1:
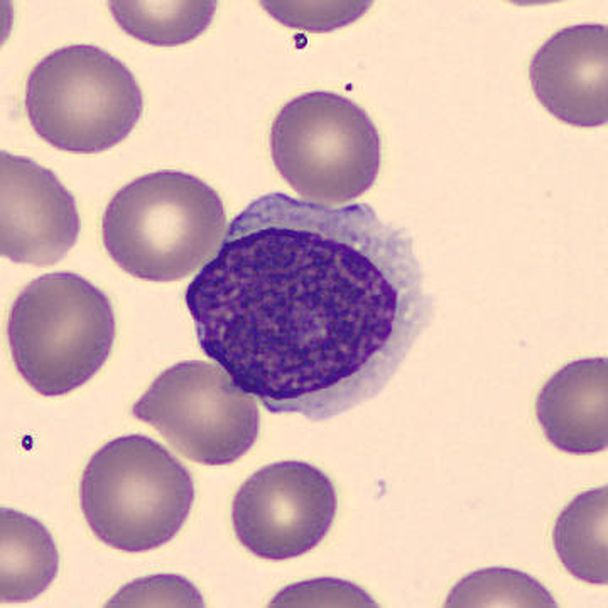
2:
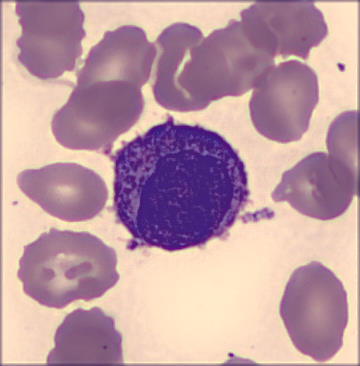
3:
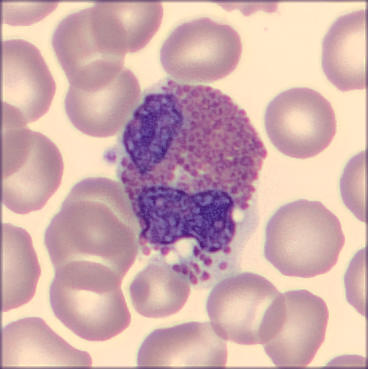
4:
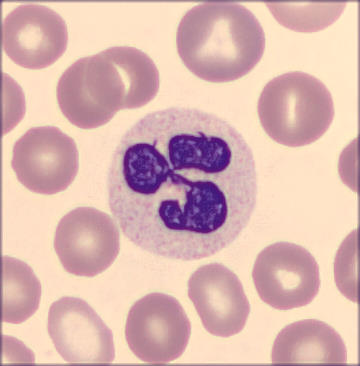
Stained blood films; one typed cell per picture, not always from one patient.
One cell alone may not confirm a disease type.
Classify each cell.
1: marginal zone lymphoma cell
2: acute promyelocytic leukemia (AML-M3) cell
3: eosinophil
4: neutrophil